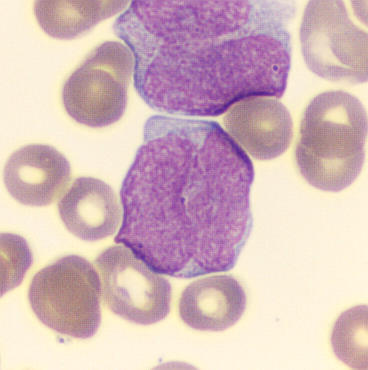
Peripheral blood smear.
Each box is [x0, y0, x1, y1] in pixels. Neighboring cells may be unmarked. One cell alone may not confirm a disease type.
Acute promyelocytic leukemia (AML-M3) cell: [109, 110, 258, 281]
Acute promyelocytic leukemia (AML-M3) cell: [113, 0, 297, 123]